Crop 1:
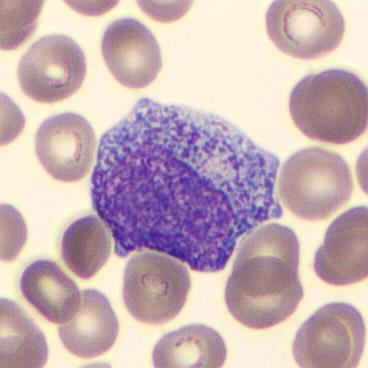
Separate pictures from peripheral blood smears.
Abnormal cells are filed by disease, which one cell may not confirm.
Promyelocyte.
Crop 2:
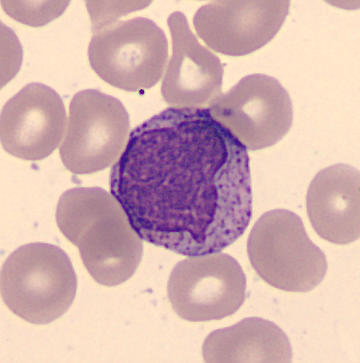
Myelocyte.